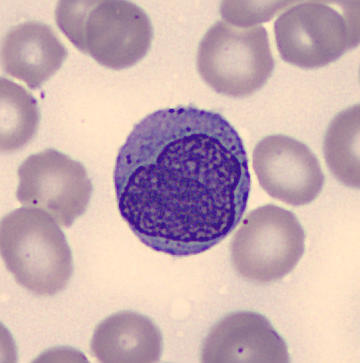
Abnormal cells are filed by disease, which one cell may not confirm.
Stained blood film.
Classified as a monoblast.